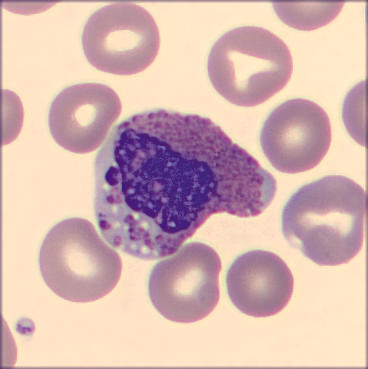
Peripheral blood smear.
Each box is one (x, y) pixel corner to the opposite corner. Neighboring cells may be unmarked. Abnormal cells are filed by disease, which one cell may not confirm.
Eosinophil: (91, 104) to (269, 261)